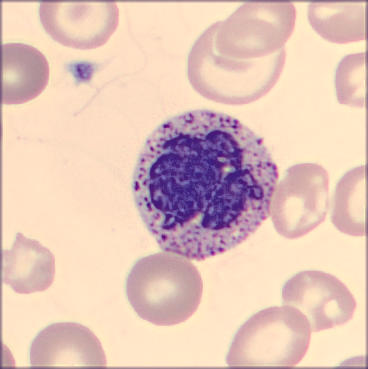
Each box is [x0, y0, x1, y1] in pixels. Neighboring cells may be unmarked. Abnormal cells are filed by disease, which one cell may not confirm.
Peripheral blood smear.
[130, 108, 279, 262]: basophil